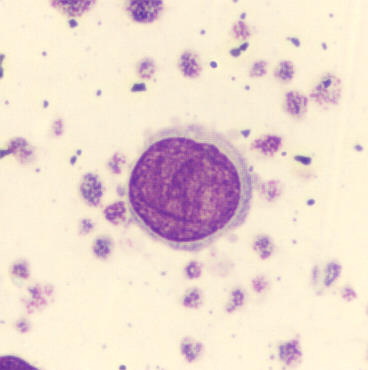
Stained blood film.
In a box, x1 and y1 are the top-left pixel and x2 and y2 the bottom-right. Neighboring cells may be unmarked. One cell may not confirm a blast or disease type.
x1=127 y1=119 x2=254 y2=252: Sézary cell